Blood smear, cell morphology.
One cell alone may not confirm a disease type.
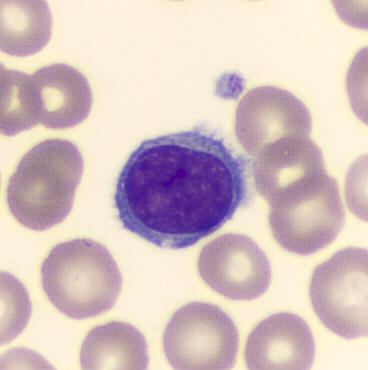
Marginal zone lymphoma cell.